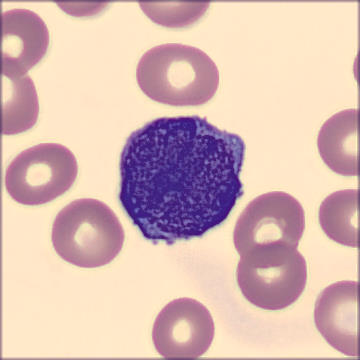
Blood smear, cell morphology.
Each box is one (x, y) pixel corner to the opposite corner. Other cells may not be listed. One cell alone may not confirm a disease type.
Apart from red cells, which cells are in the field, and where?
Acute promyelocytic leukemia (AML-M3) cell: (116, 113) to (248, 245)